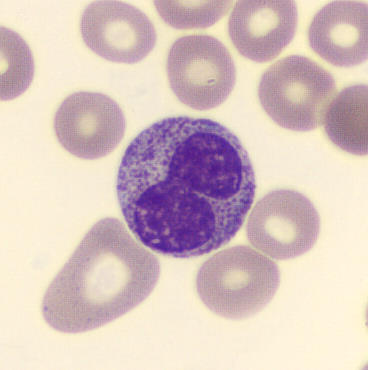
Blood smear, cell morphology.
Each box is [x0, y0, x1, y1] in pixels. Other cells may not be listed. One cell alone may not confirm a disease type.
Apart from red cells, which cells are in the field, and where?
Metamyelocyte: [114, 113, 259, 261]